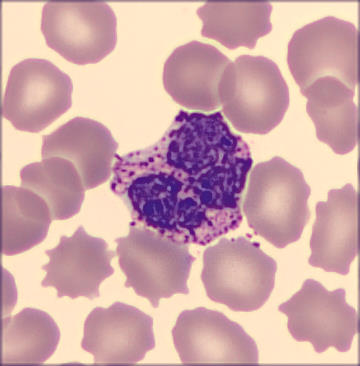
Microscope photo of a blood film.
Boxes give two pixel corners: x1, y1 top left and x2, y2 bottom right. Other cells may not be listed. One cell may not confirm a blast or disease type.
Basophil: x1=111 y1=108 x2=253 y2=247